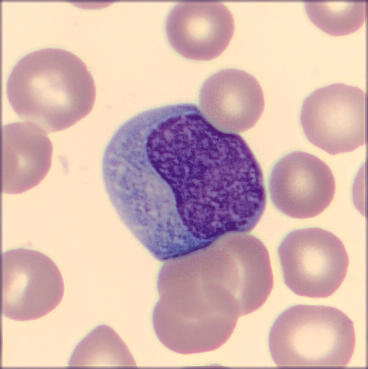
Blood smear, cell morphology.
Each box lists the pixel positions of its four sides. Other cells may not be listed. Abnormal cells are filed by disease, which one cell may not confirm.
Hyperbasophilic/activated lymphocyte: left=100, top=101, right=265, bottom=260